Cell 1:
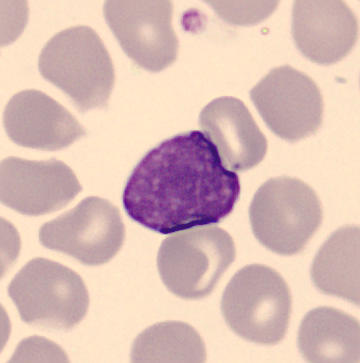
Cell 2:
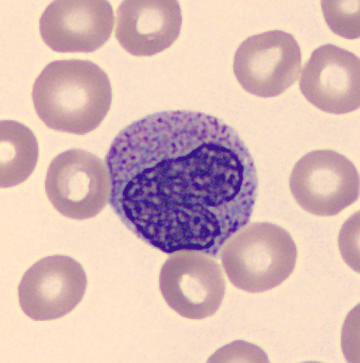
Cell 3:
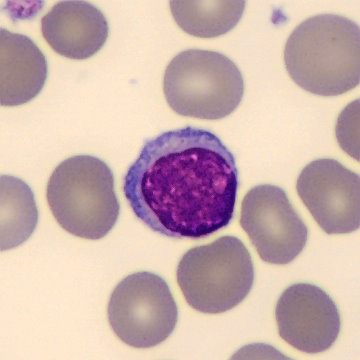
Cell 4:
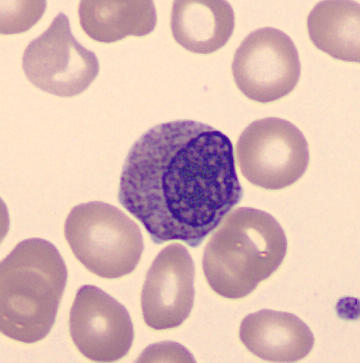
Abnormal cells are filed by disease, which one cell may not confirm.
Separate pictures from peripheral blood smears.
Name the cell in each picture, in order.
Cell 1: follicular lymphoma cell
Cell 2: metamyelocyte
Cell 3: lymphocyte
Cell 4: myelocyte